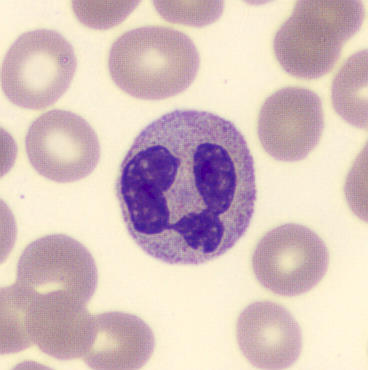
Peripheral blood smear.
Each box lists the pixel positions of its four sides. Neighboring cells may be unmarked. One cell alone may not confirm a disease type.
Neutrophil: left=115, top=107, right=260, bottom=268